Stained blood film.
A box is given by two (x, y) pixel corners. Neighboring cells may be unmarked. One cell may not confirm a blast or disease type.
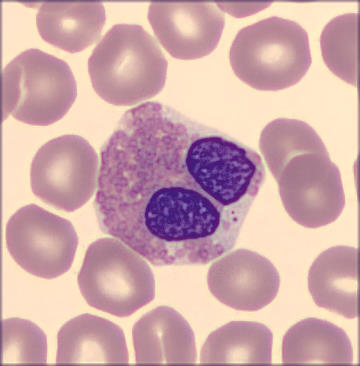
Eosinophil: (94, 100)-(263, 268)